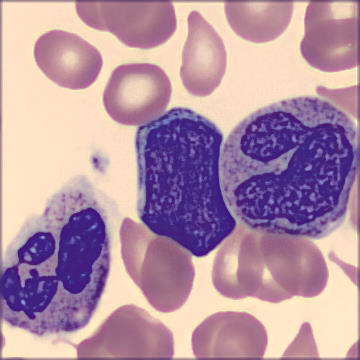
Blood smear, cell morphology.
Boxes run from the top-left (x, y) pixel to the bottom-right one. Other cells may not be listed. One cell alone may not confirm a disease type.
Neutrophil: (0, 164) to (118, 327)
Undifferentiated blast: (132, 105) to (238, 256)
Neutrophil: (224, 95) to (340, 242)
3 cells are marked: neutrophil (2) and undifferentiated blast (1).